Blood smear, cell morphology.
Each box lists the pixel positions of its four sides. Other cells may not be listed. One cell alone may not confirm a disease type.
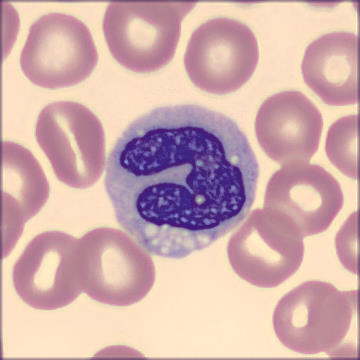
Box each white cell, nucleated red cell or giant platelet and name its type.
Monocyte: left=104, top=103, right=259, bottom=260